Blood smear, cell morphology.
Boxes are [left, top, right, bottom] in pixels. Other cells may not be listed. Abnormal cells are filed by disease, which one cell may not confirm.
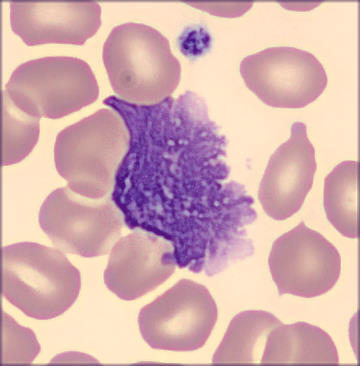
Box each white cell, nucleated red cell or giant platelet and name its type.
Lysed cell: [110, 91, 255, 279]